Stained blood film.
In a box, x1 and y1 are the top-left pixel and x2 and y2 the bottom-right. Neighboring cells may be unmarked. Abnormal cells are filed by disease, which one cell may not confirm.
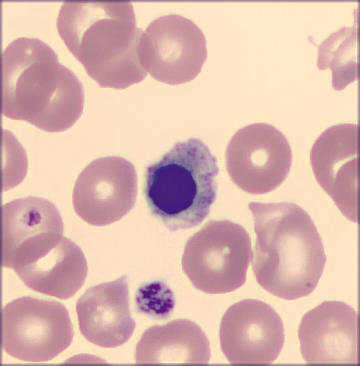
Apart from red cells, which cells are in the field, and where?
Erythroblast: x1=142 y1=138 x2=219 y2=232